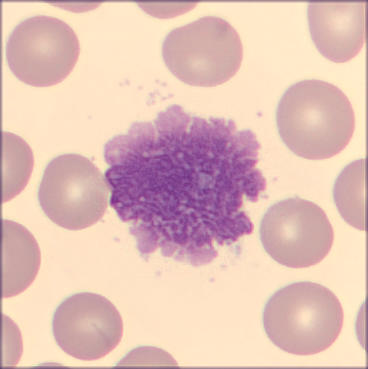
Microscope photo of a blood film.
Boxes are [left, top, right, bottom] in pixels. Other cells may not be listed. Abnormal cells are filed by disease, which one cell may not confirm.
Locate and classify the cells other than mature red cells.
Lysed cell: [101, 107, 264, 267]